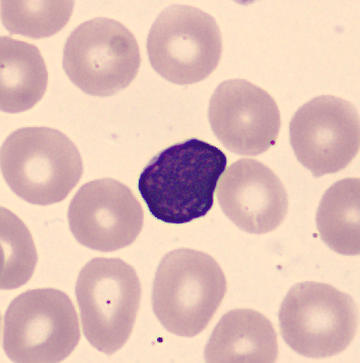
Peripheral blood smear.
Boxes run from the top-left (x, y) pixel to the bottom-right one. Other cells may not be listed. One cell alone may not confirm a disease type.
Follicular lymphoma cell: (135, 137) to (228, 224)